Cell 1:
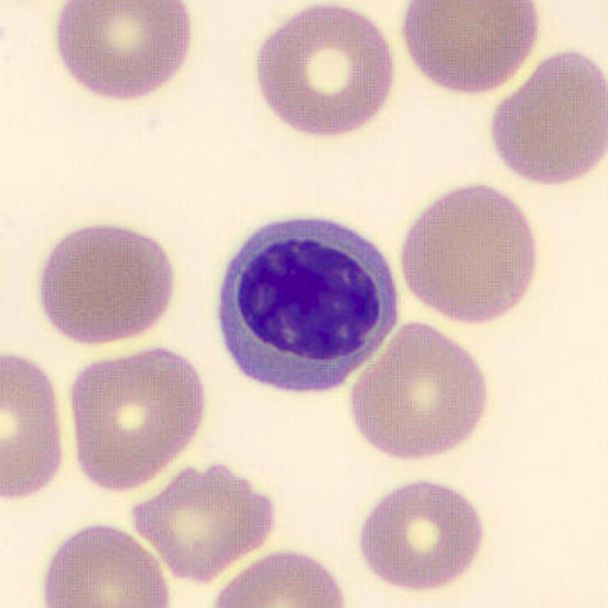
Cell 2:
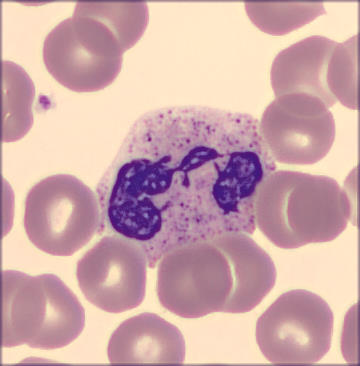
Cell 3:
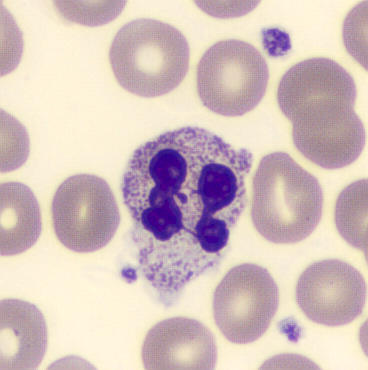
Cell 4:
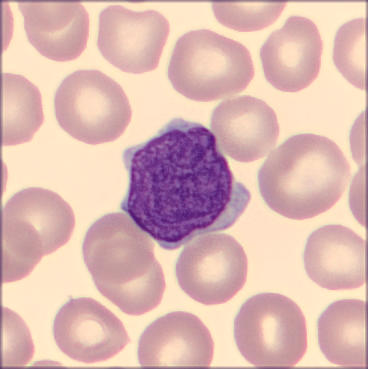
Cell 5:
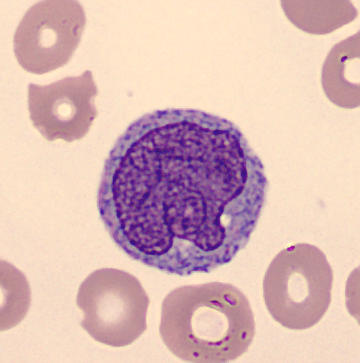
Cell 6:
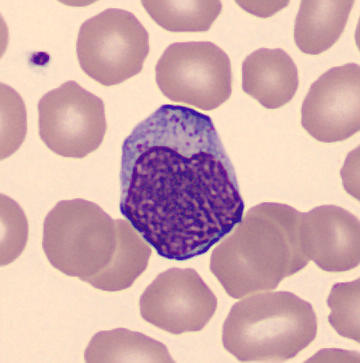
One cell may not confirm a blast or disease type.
Stained blood films; one typed cell per picture, not always from one patient.
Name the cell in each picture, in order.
Cell 1: erythroblast
Cell 2: neutrophil
Cell 3: neutrophil
Cell 4: Sézary cell
Cell 5: monoblast
Cell 6: large granular lymphocyte